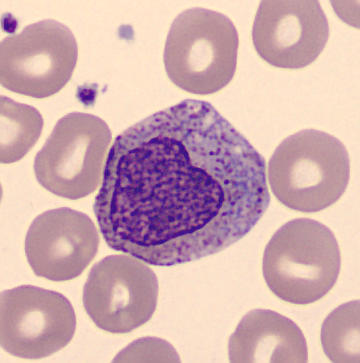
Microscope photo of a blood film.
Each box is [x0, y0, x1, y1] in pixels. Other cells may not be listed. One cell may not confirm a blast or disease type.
Myelocyte: [91, 97, 271, 269]